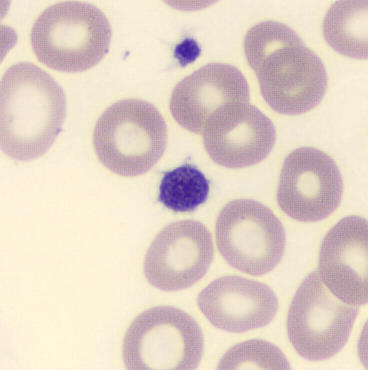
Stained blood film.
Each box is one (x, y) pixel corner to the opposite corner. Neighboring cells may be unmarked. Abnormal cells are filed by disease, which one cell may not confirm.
Giant platelet: (136, 145) to (226, 220)